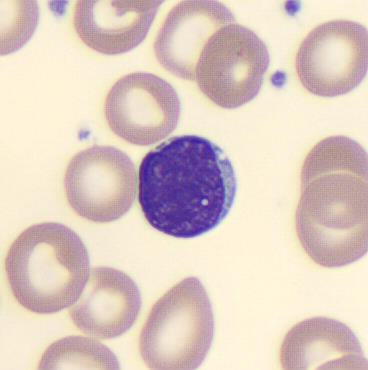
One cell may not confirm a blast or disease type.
Stained blood film.
Lymphocyte.